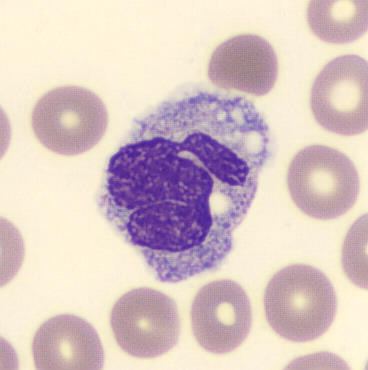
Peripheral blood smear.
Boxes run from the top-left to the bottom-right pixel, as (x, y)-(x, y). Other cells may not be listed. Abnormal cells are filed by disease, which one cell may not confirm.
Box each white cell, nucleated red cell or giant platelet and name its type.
Monocyte: (97, 86)-(272, 287)